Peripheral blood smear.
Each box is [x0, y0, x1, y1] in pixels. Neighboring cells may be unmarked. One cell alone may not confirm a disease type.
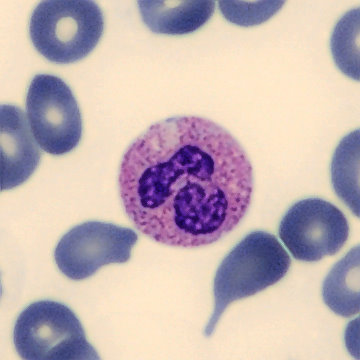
Neutrophil: [116, 113, 256, 251]